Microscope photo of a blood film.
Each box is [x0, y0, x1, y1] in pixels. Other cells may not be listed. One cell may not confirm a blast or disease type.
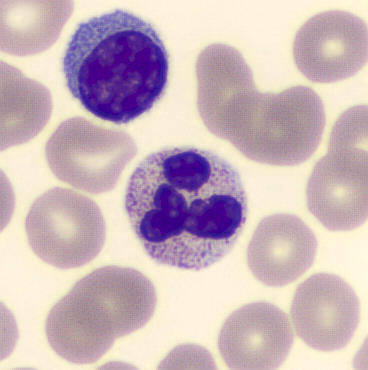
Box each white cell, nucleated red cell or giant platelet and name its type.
Lymphocyte: [61, 7, 171, 125]
Neutrophil: [123, 142, 250, 273]